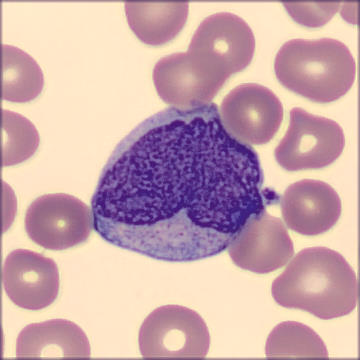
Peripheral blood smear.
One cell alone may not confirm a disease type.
Cell type: acute promyelocytic leukemia (AML-M3) cell.